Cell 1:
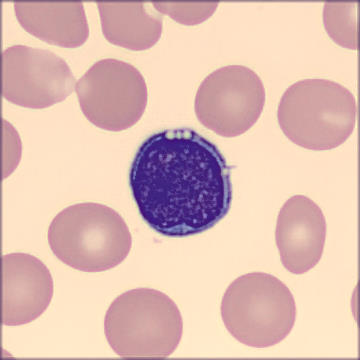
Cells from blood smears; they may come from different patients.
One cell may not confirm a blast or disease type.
Lymphocyte.
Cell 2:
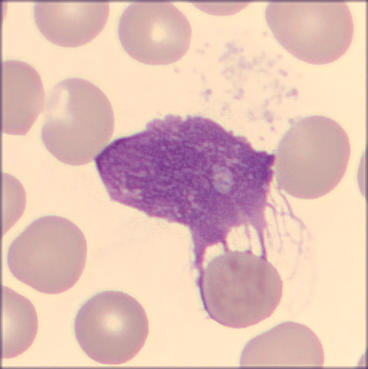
Lysed cell.